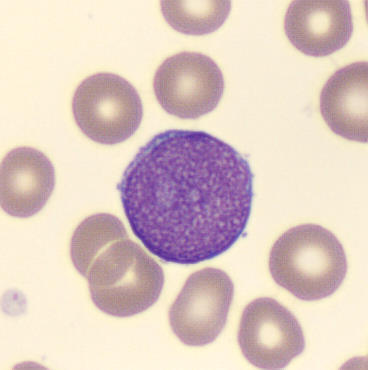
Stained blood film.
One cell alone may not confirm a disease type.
This is an undifferentiated blast.